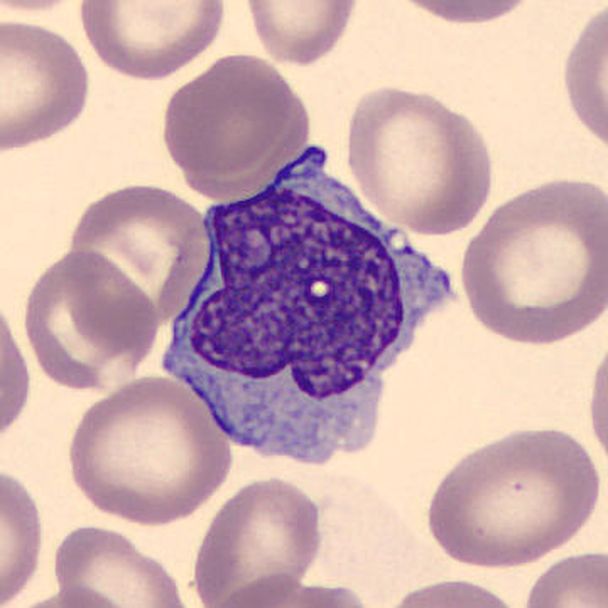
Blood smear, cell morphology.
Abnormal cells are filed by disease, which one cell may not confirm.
Monoblast.